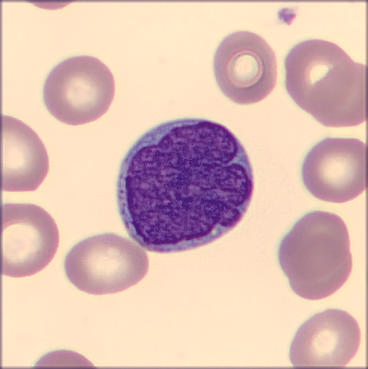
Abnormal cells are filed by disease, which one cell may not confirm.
Microscope photo of a blood film.
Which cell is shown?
Lymphoblast.